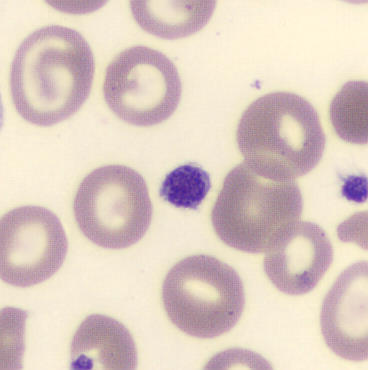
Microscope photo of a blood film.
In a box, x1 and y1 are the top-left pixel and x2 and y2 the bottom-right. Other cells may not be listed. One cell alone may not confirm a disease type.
x1=151 y1=161 x2=207 y2=219: giant platelet